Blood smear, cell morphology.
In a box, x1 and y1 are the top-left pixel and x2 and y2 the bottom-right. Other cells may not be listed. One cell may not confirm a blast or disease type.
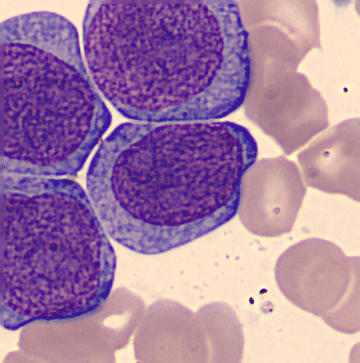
4 cells are marked: monoblast (4).
x1=0 y1=9 x2=111 y2=182: monoblast
x1=0 y1=168 x2=118 y2=332: monoblast
x1=79 y1=0 x2=254 y2=124: monoblast
x1=85 y1=111 x2=259 y2=256: monoblast